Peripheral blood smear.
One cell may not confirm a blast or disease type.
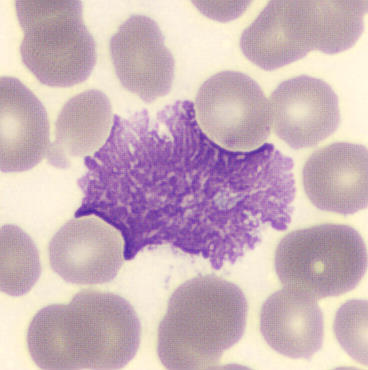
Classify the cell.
Lysed cell.